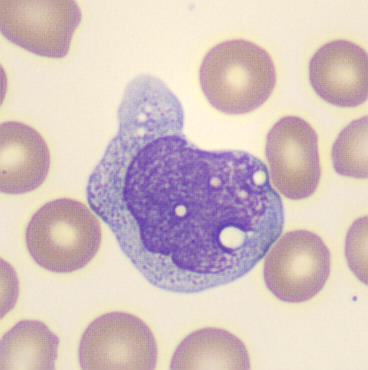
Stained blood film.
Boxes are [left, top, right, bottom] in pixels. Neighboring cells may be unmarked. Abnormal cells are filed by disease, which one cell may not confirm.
Monocyte: [84, 128, 288, 296]